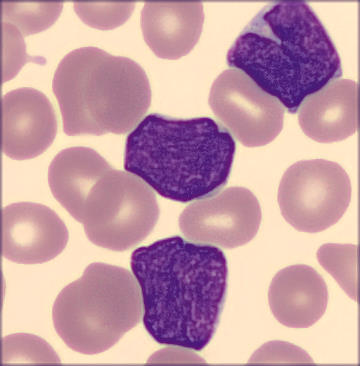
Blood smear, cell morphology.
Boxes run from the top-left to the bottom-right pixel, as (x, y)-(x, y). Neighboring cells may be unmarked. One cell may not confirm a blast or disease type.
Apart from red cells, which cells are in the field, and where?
Follicular lymphoma cell: (124, 113)-(235, 202)
Follicular lymphoma cell: (129, 236)-(229, 350)
Follicular lymphoma cell: (227, 0)-(341, 113)
3 cells are marked: follicular lymphoma cell (3).